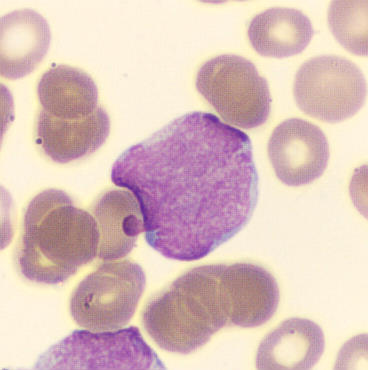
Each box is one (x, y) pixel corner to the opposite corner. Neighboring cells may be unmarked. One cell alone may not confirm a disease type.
Stained blood film.
(111, 109) to (262, 263): acute promyelocytic leukemia (AML-M3) cell